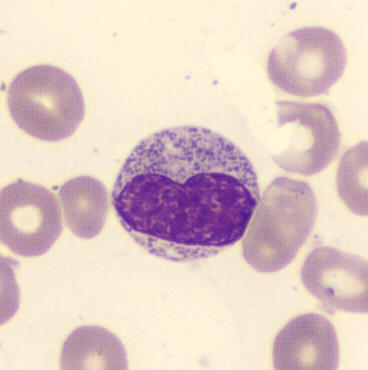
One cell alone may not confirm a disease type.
Blood smear, cell morphology.
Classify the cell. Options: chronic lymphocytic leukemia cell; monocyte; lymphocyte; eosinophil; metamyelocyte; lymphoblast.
This is a metamyelocyte.